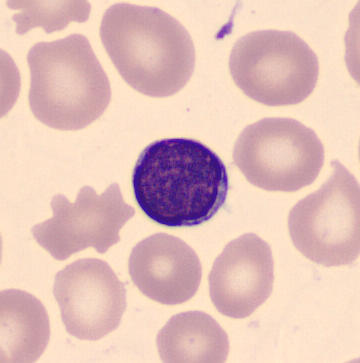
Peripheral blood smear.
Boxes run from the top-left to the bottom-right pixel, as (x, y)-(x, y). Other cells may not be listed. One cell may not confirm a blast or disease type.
Chronic lymphocytic leukemia cell: (129, 134)-(229, 229)